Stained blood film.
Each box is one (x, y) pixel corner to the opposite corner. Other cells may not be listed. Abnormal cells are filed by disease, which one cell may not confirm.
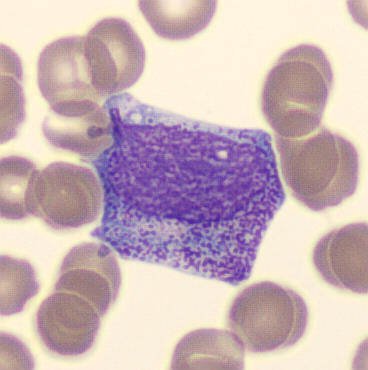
Promyelocyte: (86, 93) to (288, 287)